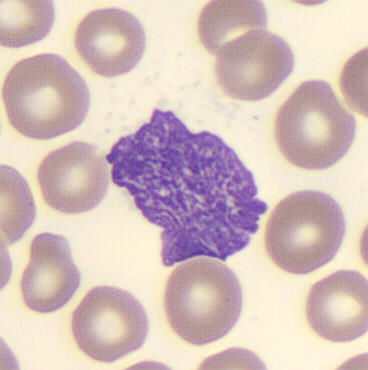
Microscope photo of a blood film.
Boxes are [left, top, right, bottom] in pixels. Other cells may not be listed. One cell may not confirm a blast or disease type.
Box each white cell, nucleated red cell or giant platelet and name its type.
Lysed cell: [103, 106, 268, 271]